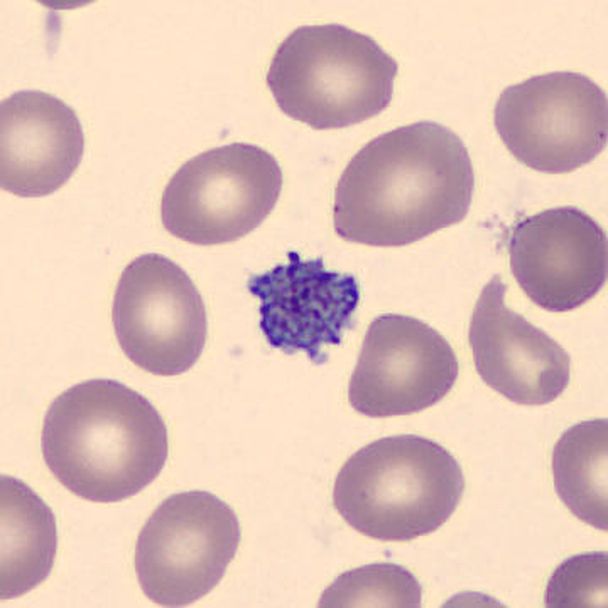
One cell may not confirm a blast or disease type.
Peripheral blood smear.
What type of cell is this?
The cell is a giant platelet.